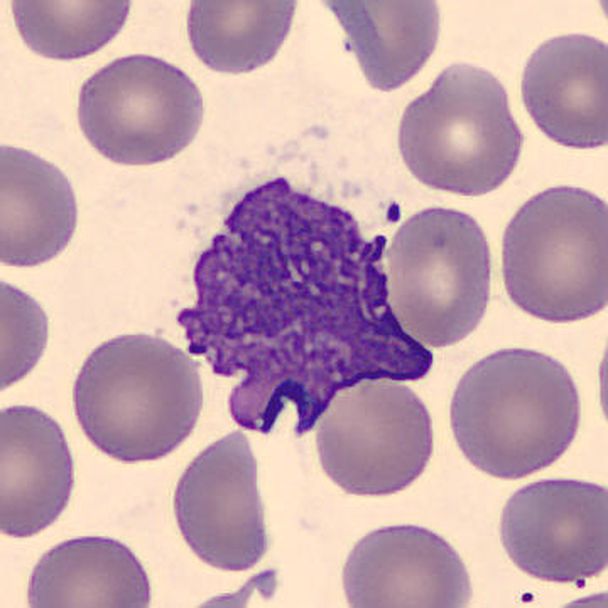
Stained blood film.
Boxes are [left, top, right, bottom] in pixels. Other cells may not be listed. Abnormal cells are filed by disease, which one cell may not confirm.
Lysed cell: [178, 176, 424, 437]